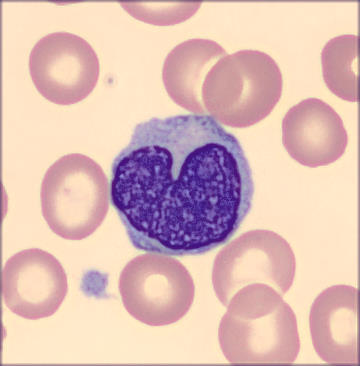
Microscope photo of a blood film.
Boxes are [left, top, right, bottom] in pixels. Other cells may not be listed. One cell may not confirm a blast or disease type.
[108, 114, 255, 259]: follicular lymphoma cell